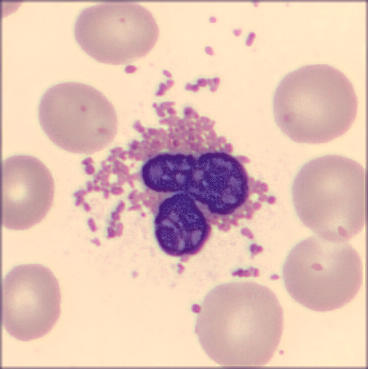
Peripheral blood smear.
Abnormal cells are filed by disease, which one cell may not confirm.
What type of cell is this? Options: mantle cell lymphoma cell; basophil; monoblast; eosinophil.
The cell is an eosinophil.